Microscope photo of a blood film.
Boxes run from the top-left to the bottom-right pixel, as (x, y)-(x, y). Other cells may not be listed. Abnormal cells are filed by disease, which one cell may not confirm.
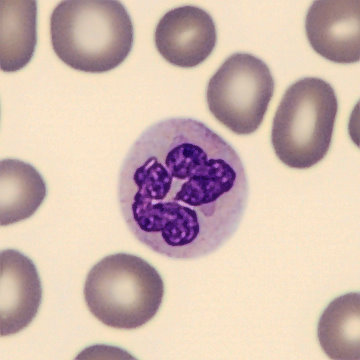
Neutrophil: (116, 115)-(251, 263)